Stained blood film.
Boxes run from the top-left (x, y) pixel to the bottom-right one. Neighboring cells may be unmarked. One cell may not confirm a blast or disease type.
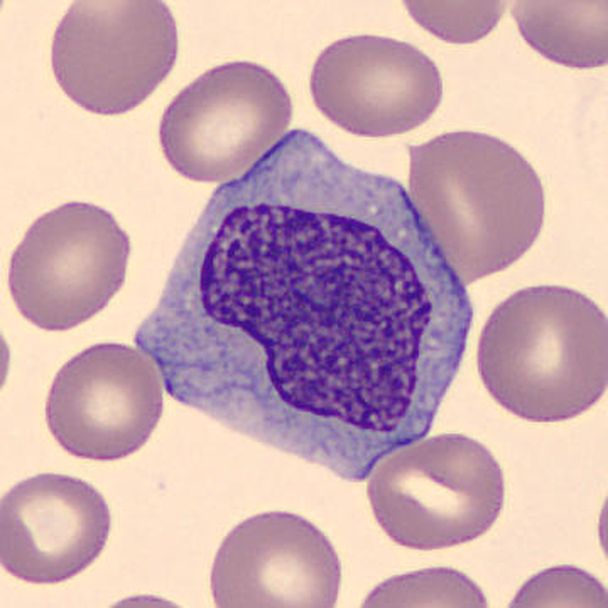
Monocyte: (139, 131) to (470, 484)